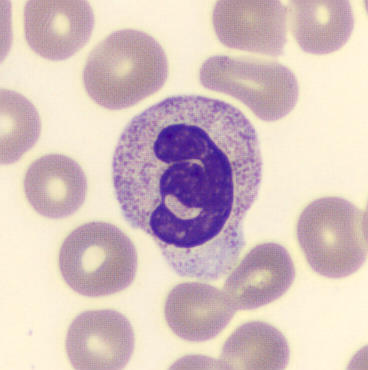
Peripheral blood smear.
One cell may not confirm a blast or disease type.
Neutrophil.